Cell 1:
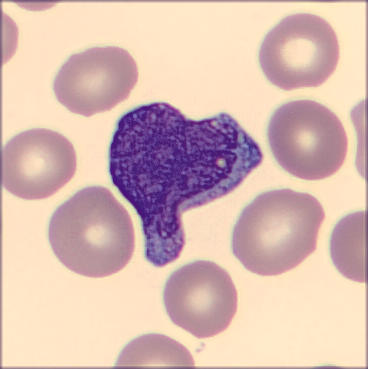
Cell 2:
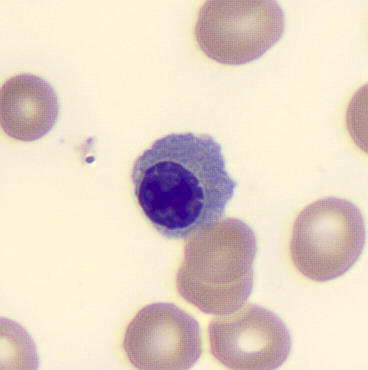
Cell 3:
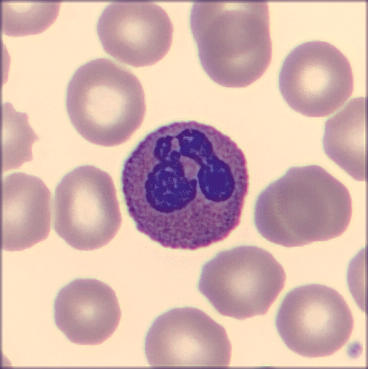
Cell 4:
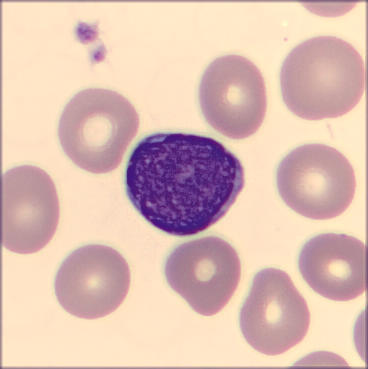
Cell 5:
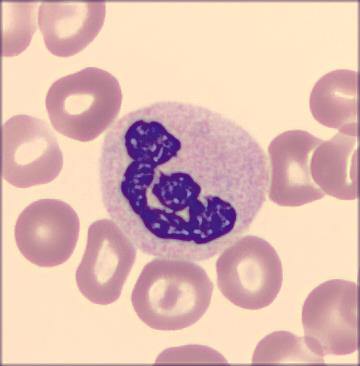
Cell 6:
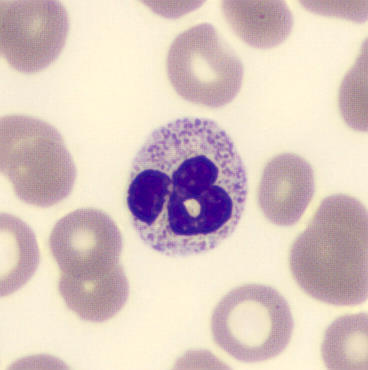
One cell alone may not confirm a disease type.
Separate pictures from peripheral blood smears.
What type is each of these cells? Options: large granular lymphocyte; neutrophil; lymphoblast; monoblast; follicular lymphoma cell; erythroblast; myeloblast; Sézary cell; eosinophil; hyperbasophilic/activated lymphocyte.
Cell 1: myeloblast
Cell 2: erythroblast
Cell 3: eosinophil
Cell 4: lymphoblast
Cell 5: neutrophil
Cell 6: neutrophil